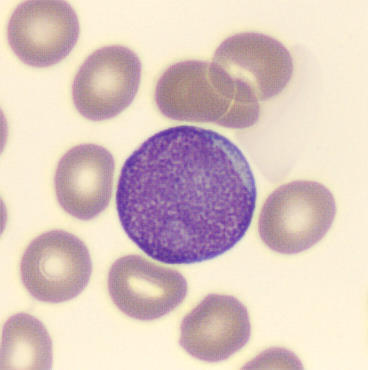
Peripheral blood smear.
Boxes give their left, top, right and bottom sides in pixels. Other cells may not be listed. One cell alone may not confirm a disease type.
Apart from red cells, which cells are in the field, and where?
Undifferentiated blast: left=114, top=122, right=259, bottom=267